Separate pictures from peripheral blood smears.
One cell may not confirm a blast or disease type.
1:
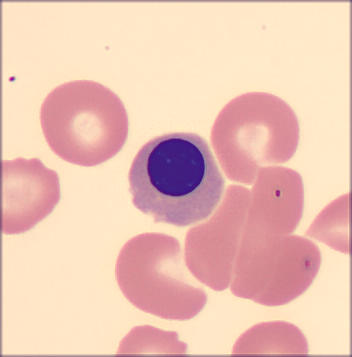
Erythroblast.
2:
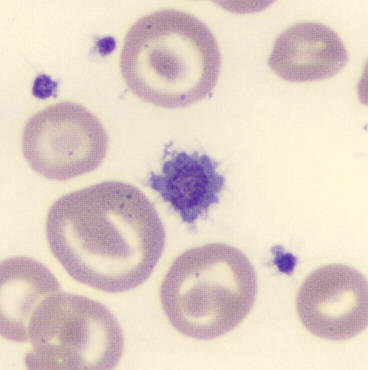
Giant platelet.